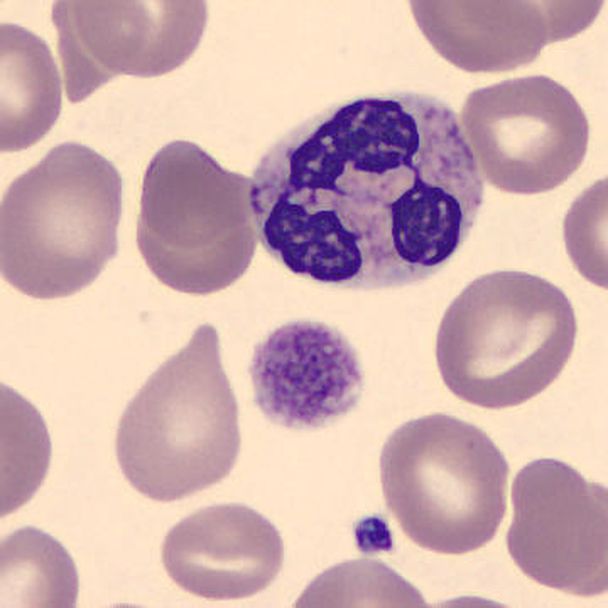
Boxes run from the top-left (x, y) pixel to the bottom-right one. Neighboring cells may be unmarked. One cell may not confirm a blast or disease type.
Blood smear, cell morphology.
(250, 86) to (487, 294): neutrophil